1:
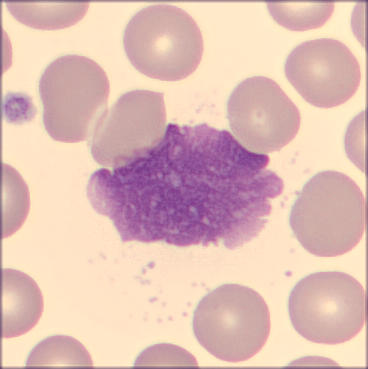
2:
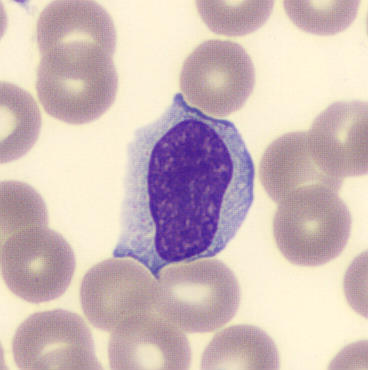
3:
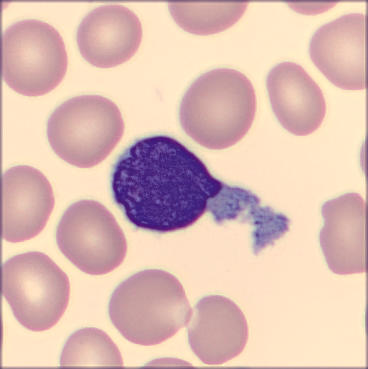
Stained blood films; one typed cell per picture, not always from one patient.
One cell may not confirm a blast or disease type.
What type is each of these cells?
1: lysed cell
2: hyperbasophilic/activated lymphocyte
3: Sézary cell